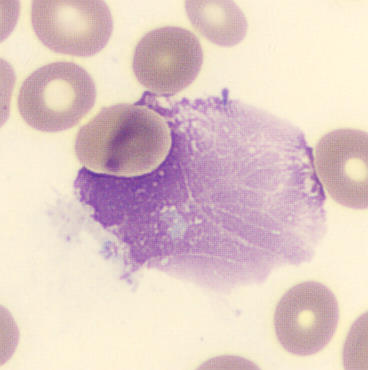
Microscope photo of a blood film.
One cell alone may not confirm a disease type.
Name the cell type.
Lysed cell.